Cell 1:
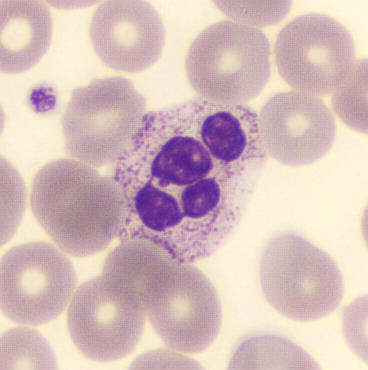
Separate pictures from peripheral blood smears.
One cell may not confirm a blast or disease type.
Neutrophil.
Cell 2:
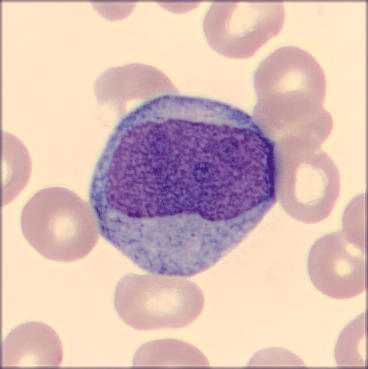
Monoblast.
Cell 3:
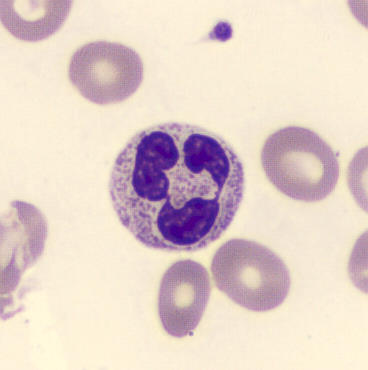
Neutrophil.
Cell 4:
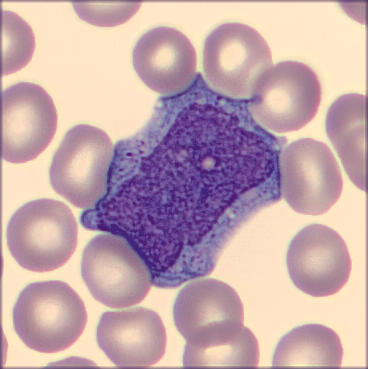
Monoblast.
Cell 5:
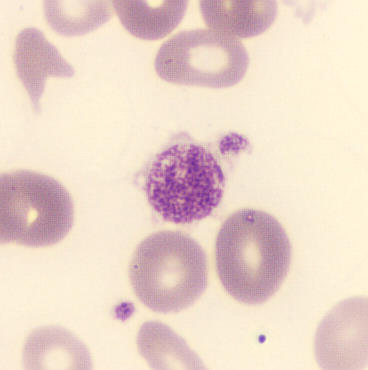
Giant platelet.
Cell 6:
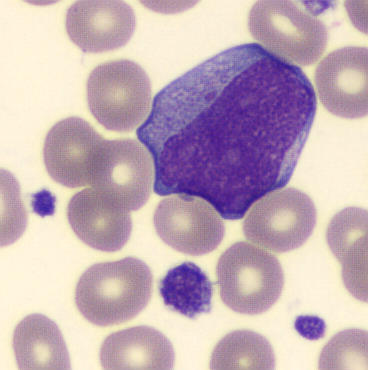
Myeloblast.